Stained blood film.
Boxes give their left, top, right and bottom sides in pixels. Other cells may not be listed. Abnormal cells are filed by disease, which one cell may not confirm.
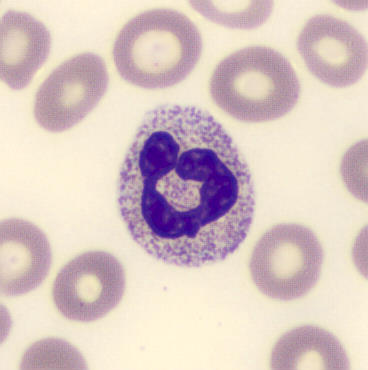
left=114, top=102, right=259, bottom=271: neutrophil